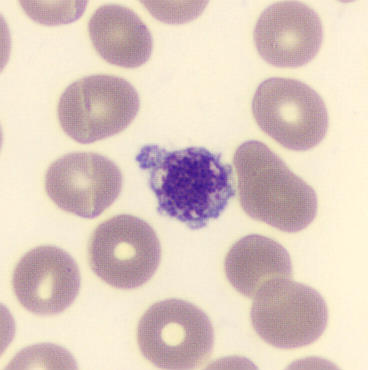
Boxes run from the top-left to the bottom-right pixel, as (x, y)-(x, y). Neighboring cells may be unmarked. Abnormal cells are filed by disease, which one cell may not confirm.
Peripheral blood smear.
Giant platelet: (141, 142)-(235, 230)